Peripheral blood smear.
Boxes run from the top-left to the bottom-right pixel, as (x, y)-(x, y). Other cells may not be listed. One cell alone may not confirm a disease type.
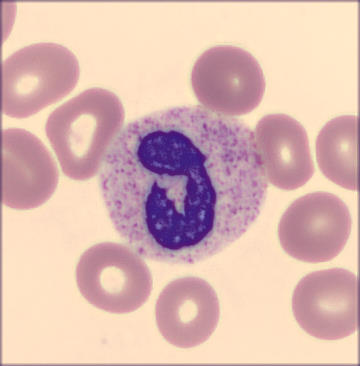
Neutrophil: (97, 104)-(268, 266)